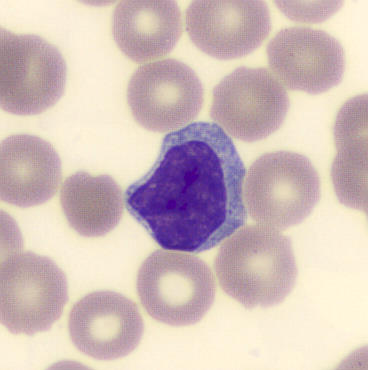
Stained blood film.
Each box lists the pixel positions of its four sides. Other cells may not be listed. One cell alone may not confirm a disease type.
Lymphocyte: left=124, top=119, right=249, bottom=254